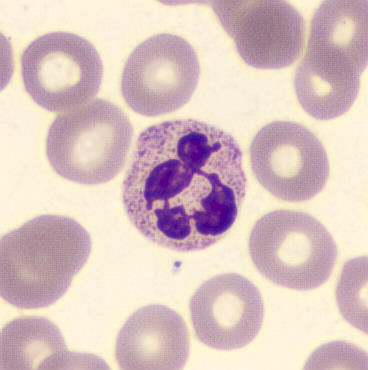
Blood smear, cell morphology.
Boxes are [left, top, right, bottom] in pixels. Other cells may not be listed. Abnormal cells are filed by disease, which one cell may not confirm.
[121, 115, 249, 253]: neutrophil